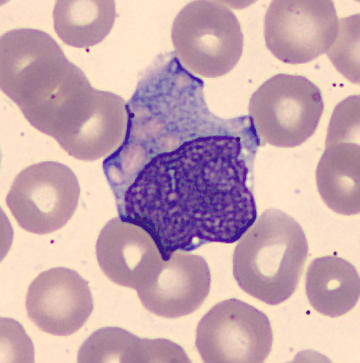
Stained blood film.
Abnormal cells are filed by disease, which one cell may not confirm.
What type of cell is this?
This is a myeloblast.